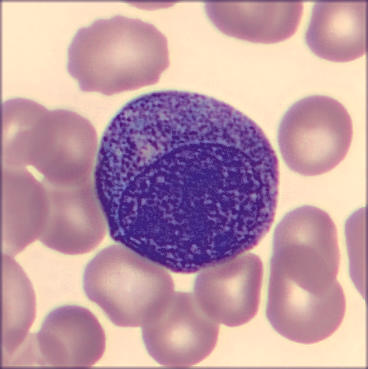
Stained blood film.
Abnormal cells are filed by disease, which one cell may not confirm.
Promyelocyte.